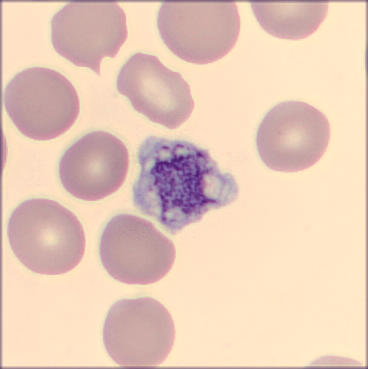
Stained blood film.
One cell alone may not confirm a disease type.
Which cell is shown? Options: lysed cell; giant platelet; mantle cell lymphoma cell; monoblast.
This is a giant platelet.